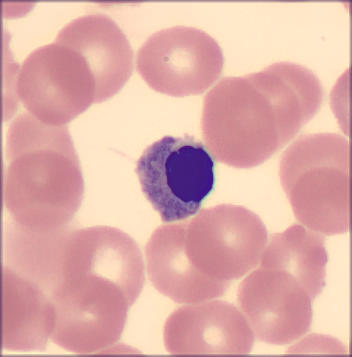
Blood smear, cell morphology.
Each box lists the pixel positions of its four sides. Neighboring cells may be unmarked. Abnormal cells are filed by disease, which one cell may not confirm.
Erythroblast: left=135, top=131, right=217, bottom=220